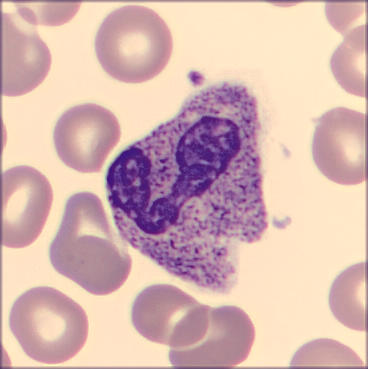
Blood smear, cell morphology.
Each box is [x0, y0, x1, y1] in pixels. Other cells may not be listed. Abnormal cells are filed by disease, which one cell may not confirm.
Neutrophil: [106, 81, 268, 295]